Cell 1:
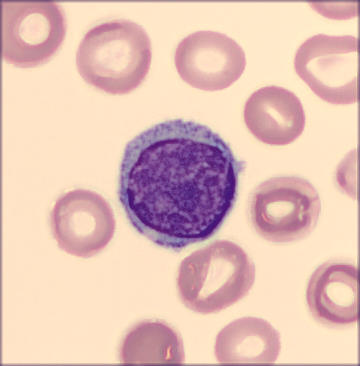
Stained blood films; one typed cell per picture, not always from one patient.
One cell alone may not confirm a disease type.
Chronic lymphocytic leukemia cell.
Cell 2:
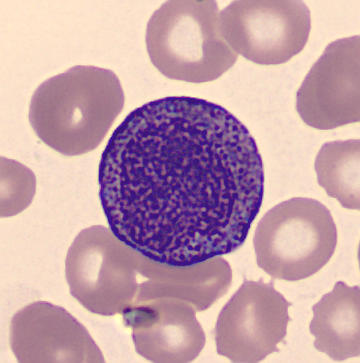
Promyelocyte.
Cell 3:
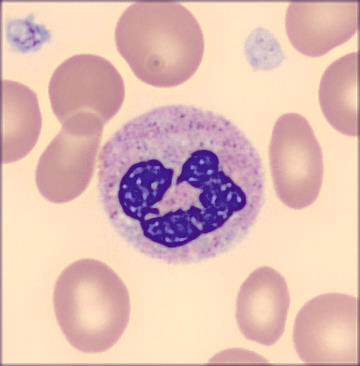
Neutrophil.